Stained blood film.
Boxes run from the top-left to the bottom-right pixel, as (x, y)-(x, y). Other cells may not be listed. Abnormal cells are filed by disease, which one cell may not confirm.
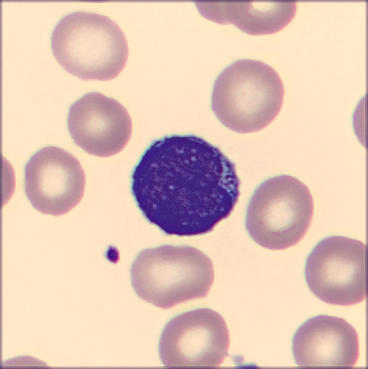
(128, 131)-(241, 238): lymphoblast